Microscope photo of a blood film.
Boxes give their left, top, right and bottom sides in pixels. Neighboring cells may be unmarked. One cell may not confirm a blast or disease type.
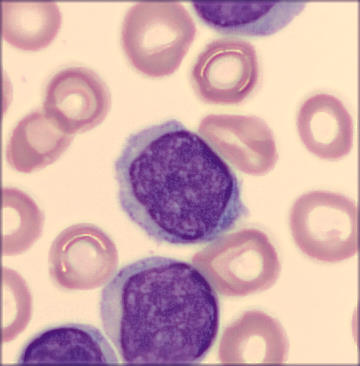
left=100, top=251, right=220, bottom=365: chronic lymphocytic leukemia cell
left=113, top=117, right=242, bottom=249: chronic lymphocytic leukemia cell